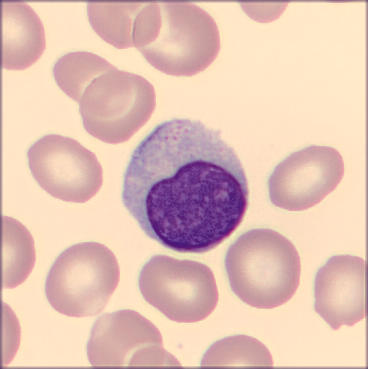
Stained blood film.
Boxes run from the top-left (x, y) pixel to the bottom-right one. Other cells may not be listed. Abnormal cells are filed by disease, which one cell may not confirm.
Lymphocyte: (120, 118) to (250, 254)